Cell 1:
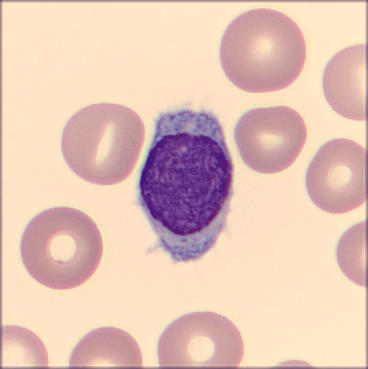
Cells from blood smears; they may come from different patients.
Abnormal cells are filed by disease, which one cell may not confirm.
Marginal zone lymphoma cell.
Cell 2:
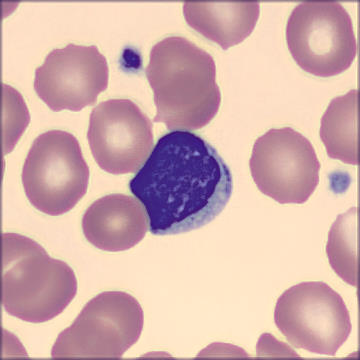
Chronic lymphocytic leukemia cell.
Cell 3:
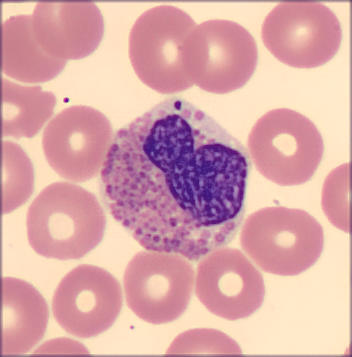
Eosinophil.
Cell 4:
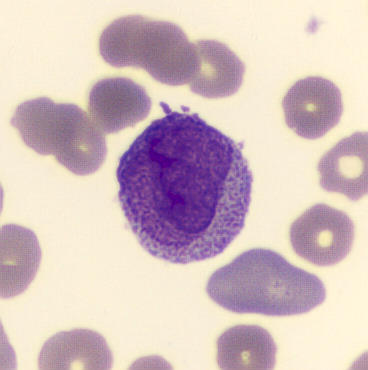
Acute promyelocytic leukemia (AML-M3) cell.